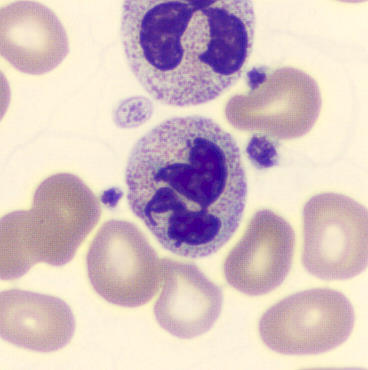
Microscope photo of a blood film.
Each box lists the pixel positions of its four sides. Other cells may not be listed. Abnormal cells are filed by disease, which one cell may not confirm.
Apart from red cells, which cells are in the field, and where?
Neutrophil: left=124, top=114, right=249, bottom=260